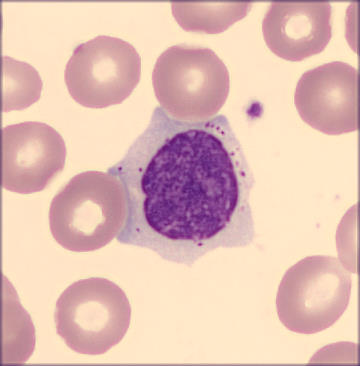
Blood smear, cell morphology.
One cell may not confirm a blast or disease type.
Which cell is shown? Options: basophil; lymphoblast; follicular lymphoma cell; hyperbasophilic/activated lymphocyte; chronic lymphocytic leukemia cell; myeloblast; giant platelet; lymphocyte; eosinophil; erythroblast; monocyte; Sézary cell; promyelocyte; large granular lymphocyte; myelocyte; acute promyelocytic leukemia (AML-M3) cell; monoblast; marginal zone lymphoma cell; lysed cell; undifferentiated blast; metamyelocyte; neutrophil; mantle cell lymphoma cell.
This is a large granular lymphocyte.